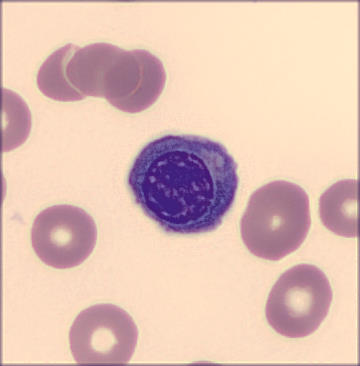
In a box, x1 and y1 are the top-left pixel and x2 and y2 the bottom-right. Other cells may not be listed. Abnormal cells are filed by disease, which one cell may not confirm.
Blood smear, cell morphology.
Erythroblast: x1=126 y1=132 x2=239 y2=237